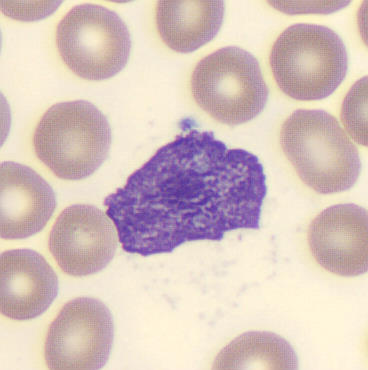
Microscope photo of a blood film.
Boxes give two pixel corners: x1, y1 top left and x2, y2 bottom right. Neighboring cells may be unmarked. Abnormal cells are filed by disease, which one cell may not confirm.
Lysed cell: x1=102 y1=119 x2=271 y2=259